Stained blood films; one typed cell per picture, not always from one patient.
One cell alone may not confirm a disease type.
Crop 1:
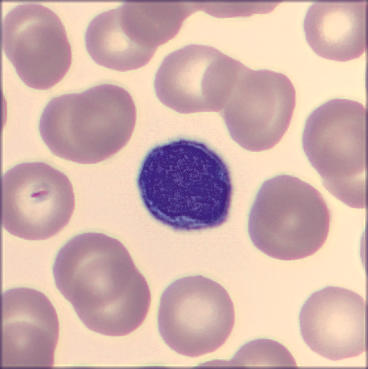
Lymphocyte.
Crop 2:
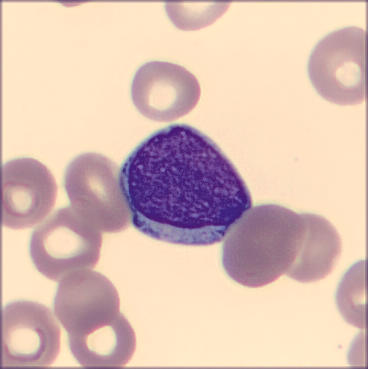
Undifferentiated blast.
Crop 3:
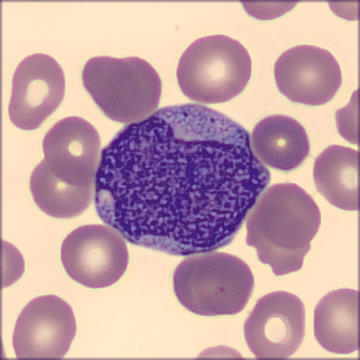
Acute promyelocytic leukemia (AML-M3) cell.